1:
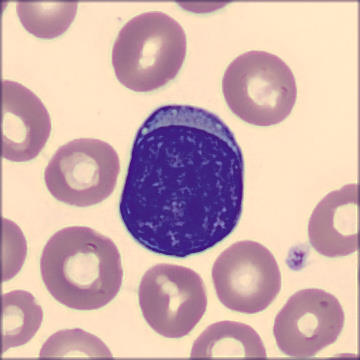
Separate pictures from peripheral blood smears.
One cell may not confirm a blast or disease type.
Mantle cell lymphoma cell.
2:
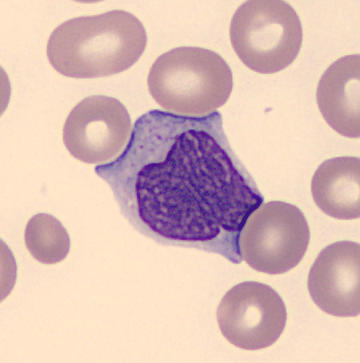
Hyperbasophilic/activated lymphocyte.
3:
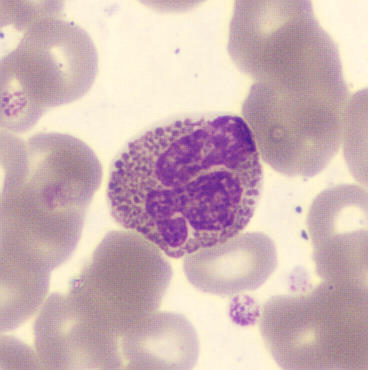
Eosinophil.